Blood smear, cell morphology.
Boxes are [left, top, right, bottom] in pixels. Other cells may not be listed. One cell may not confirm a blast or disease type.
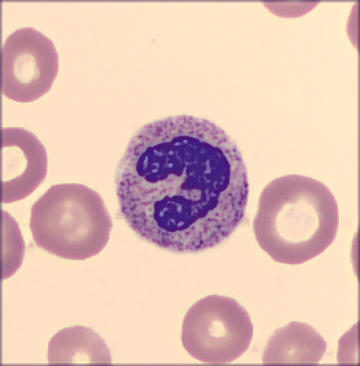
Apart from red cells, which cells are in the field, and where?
Neutrophil: [113, 113, 251, 257]